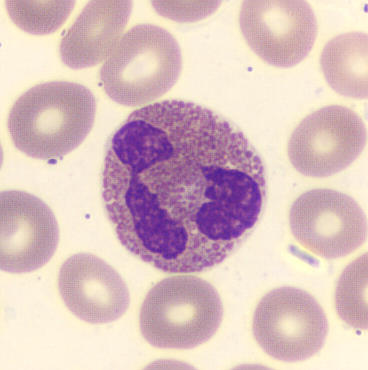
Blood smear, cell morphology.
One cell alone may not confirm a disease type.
The cell is an eosinophil.